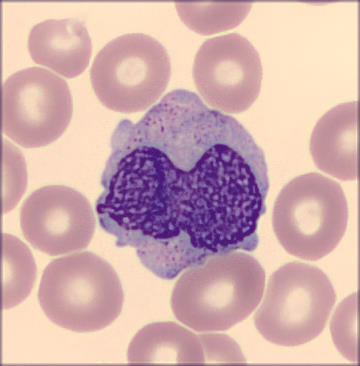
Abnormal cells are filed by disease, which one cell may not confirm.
Stained blood film.
Monocyte.